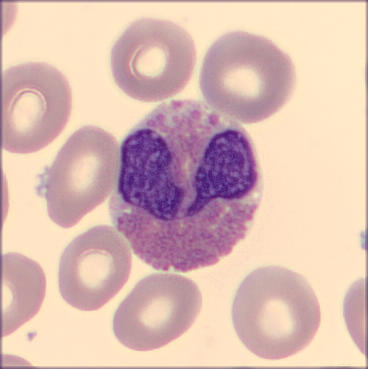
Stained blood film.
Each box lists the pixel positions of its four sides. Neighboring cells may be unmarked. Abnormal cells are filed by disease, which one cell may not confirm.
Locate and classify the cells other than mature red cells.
Eosinophil: left=106, top=99, right=263, bottom=274